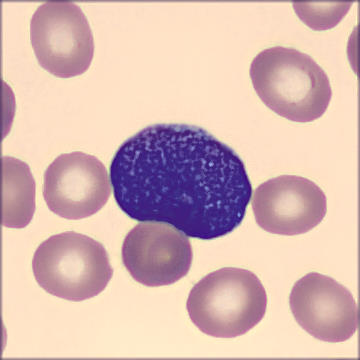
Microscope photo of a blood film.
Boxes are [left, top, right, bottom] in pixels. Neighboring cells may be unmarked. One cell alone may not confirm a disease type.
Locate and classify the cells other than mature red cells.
Undifferentiated blast: [109, 119, 253, 241]